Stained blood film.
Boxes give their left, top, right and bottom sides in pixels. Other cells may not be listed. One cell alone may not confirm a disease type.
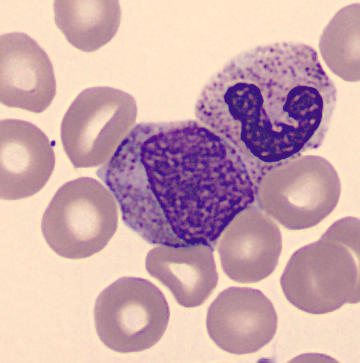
left=102, top=117, right=252, bottom=251: myelocyte